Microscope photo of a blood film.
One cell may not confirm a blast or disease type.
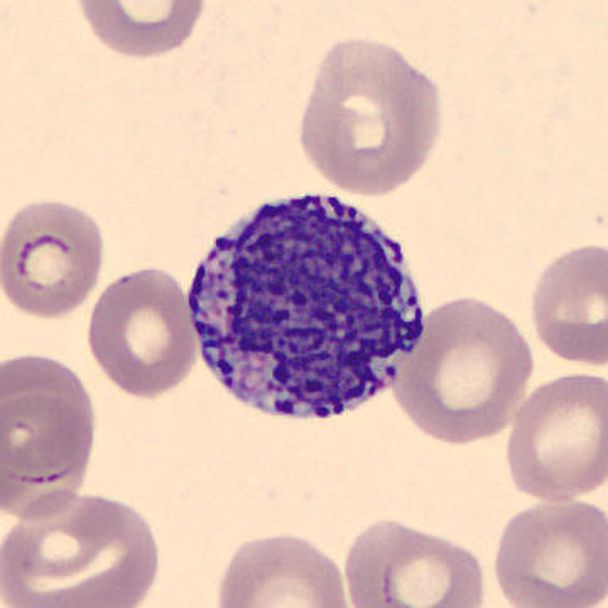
Basophil.